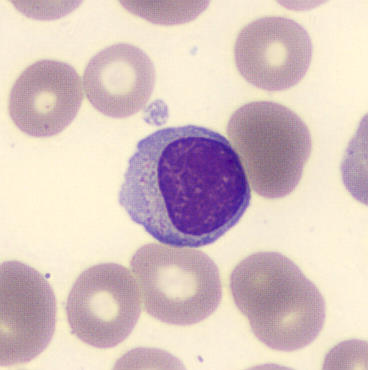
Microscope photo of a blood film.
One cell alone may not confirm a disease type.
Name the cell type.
Large granular lymphocyte.